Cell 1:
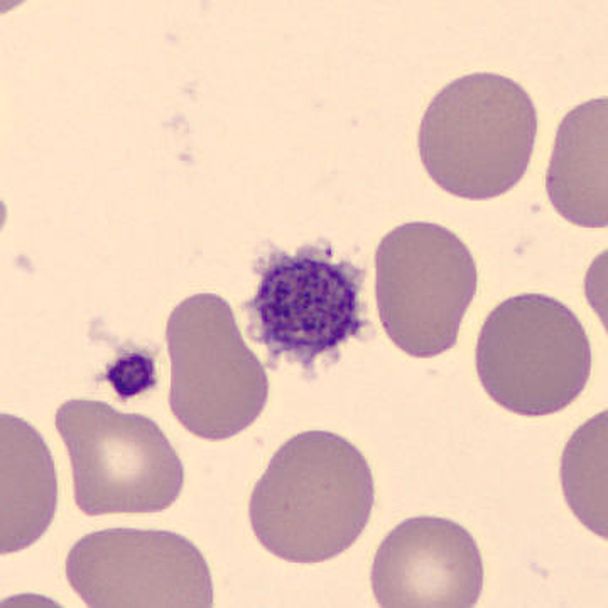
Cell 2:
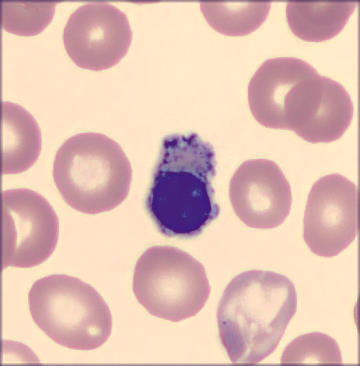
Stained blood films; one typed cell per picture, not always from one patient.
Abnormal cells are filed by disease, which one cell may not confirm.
Cell 1: giant platelet
Cell 2: erythroblast